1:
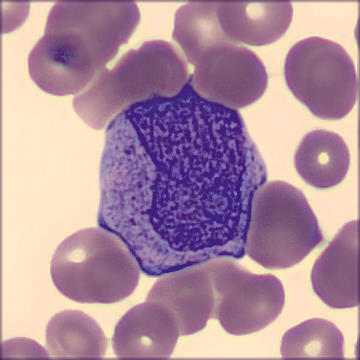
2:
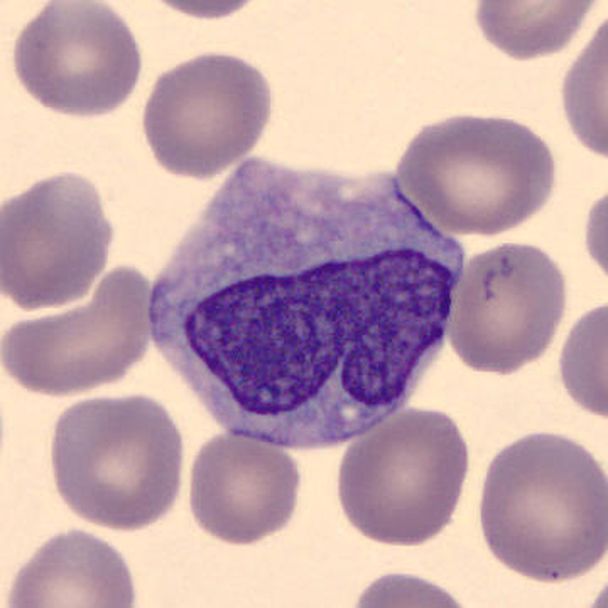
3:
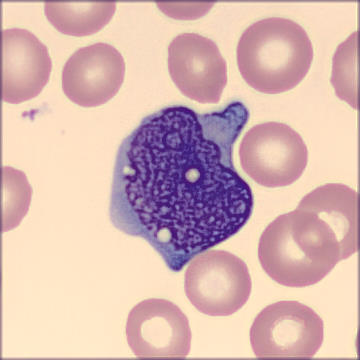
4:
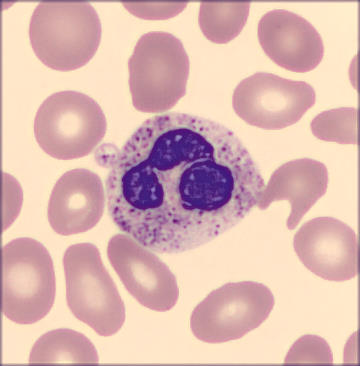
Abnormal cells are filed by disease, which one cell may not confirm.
Cells from blood smears; they may come from different patients.
1: acute promyelocytic leukemia (AML-M3) cell
2: monocyte
3: undifferentiated blast
4: neutrophil